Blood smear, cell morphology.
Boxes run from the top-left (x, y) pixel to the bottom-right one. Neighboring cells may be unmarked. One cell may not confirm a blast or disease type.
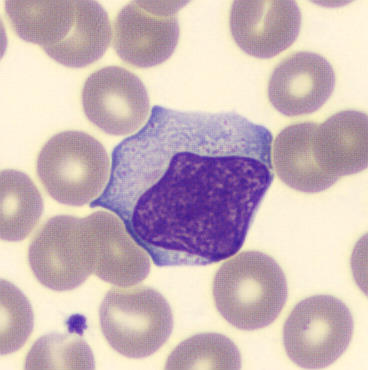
Hyperbasophilic/activated lymphocyte: (93, 105) to (276, 269)